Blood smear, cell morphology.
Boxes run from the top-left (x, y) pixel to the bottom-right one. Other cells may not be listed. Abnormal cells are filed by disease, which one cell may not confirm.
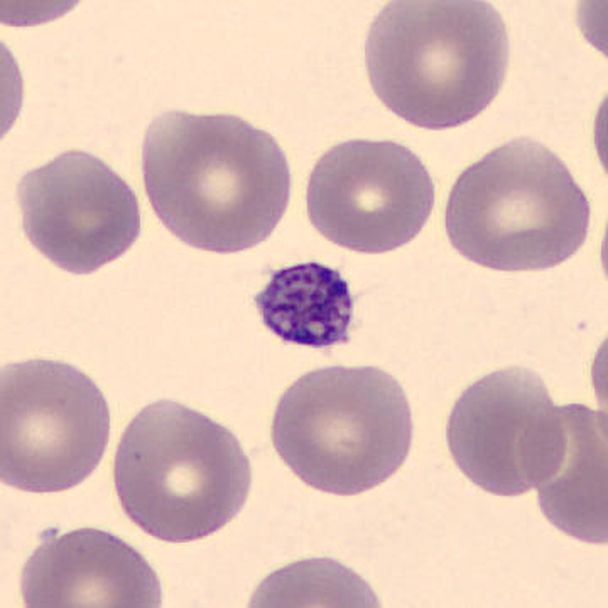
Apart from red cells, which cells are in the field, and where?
Giant platelet: (255, 229) to (379, 377)